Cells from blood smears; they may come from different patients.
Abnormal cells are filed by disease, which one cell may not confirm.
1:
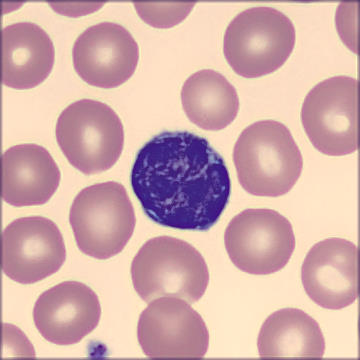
Chronic lymphocytic leukemia cell.
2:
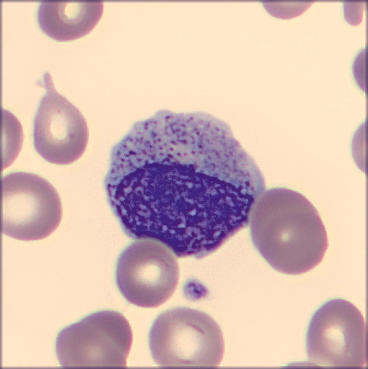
Myelocyte.
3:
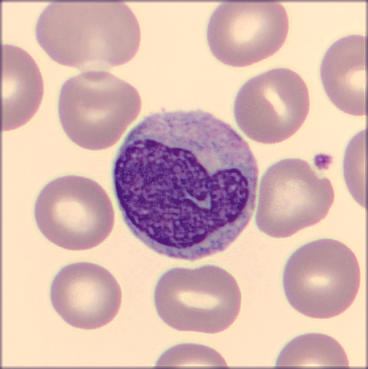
Monocyte.